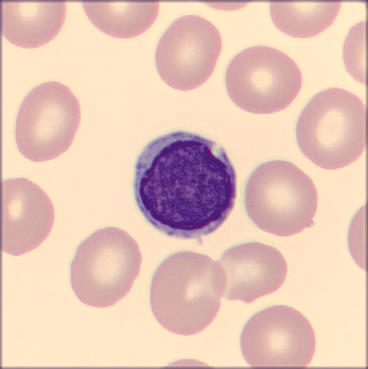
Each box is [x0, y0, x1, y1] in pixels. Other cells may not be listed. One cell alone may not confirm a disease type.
Peripheral blood smear.
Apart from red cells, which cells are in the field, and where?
Lymphocyte: [132, 127, 237, 239]